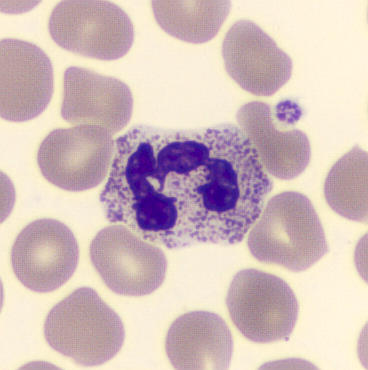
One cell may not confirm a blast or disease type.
Peripheral blood smear.
This is a neutrophil.